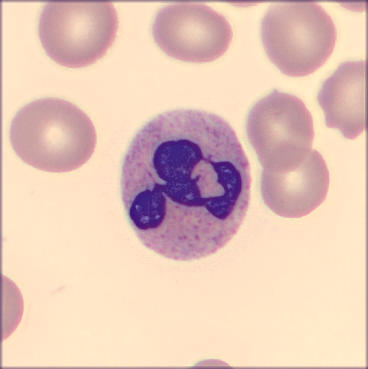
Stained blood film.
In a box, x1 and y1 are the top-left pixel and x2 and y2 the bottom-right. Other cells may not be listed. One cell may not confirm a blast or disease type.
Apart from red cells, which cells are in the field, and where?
Neutrophil: x1=118 y1=106 x2=254 y2=261